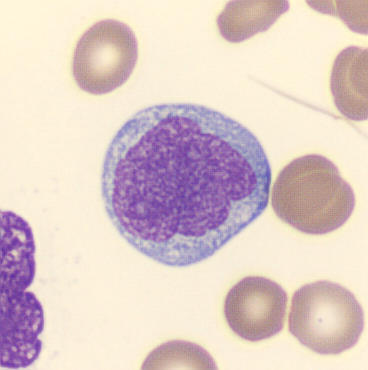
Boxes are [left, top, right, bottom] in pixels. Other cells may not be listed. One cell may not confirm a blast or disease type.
Peripheral blood smear.
[98, 98, 274, 270]: monoblast